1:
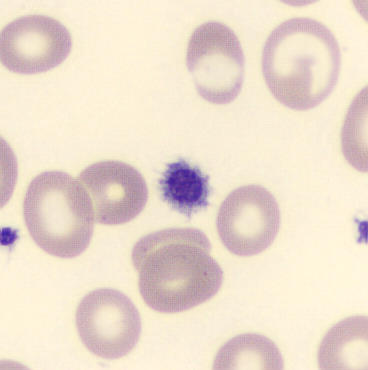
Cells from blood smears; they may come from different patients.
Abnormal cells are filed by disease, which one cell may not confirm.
Giant platelet.
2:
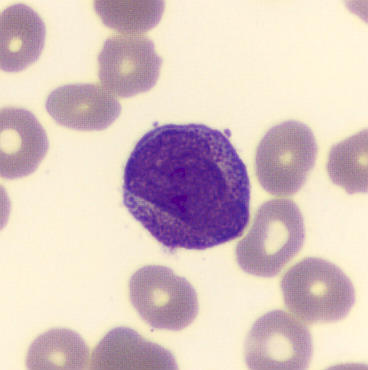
Acute promyelocytic leukemia (AML-M3) cell.
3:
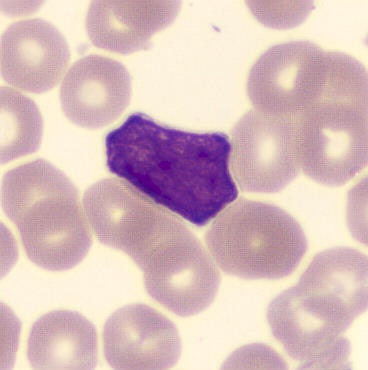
Follicular lymphoma cell.
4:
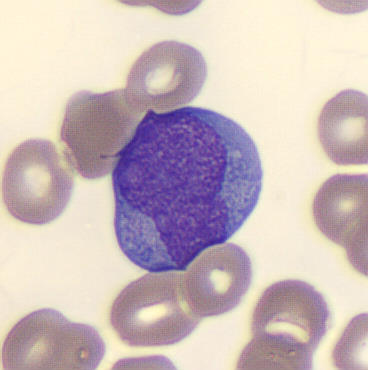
Myeloblast.
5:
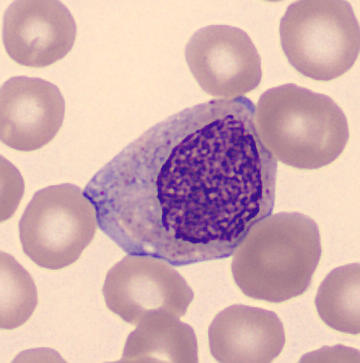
Myelocyte.
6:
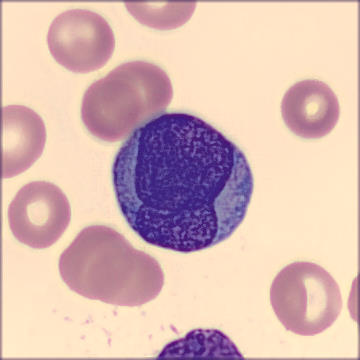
Acute promyelocytic leukemia (AML-M3) cell.